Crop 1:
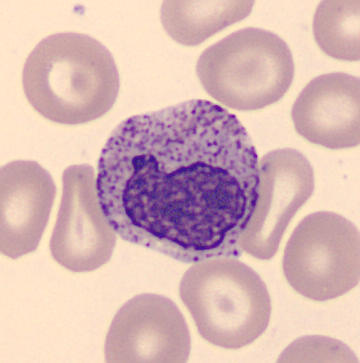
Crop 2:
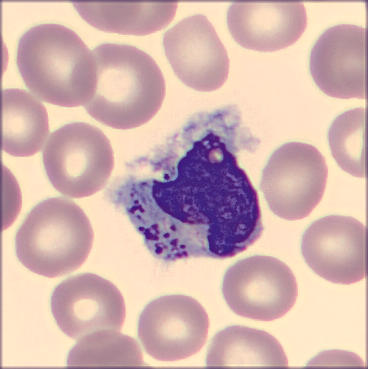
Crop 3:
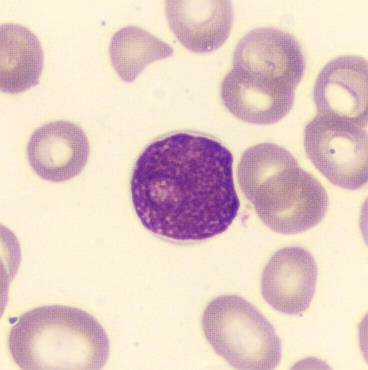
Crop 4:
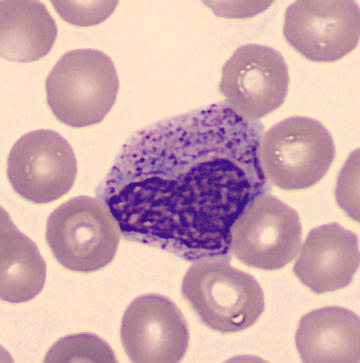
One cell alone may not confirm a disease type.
Stained blood films; one typed cell per picture, not always from one patient.
Crop 1: metamyelocyte
Crop 2: large granular lymphocyte
Crop 3: lymphoblast
Crop 4: metamyelocyte